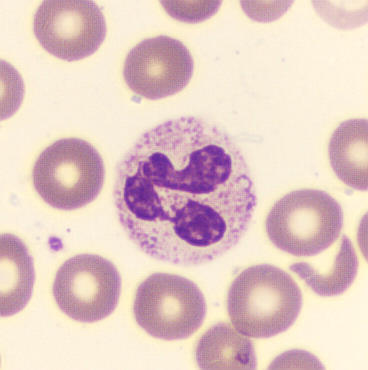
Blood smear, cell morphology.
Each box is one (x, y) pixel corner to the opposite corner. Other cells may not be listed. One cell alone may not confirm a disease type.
Neutrophil: (110, 114) to (259, 269)